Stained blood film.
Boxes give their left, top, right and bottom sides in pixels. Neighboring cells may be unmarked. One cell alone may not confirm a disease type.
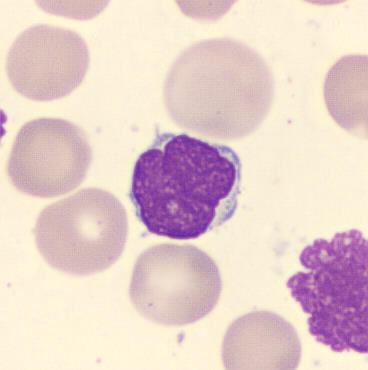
left=128, top=130, right=243, bottom=240: follicular lymphoma cell
left=279, top=219, right=368, bottom=323: lysed cell